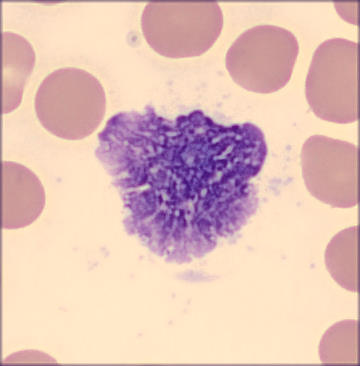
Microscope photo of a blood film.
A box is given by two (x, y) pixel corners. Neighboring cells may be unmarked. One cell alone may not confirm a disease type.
(93, 103)-(267, 266): lysed cell